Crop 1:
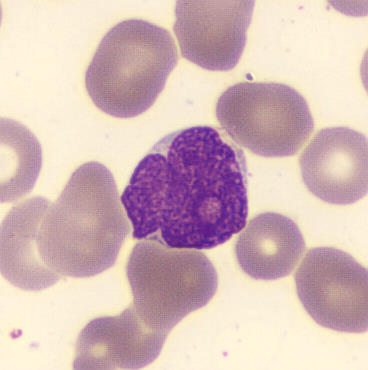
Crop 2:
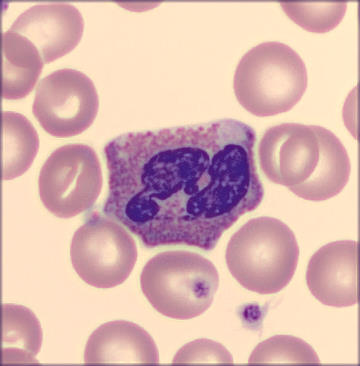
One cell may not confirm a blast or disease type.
Stained blood films; one typed cell per picture, not always from one patient.
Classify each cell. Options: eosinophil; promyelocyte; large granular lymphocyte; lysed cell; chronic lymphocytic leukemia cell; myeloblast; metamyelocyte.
Crop 1: myeloblast
Crop 2: eosinophil